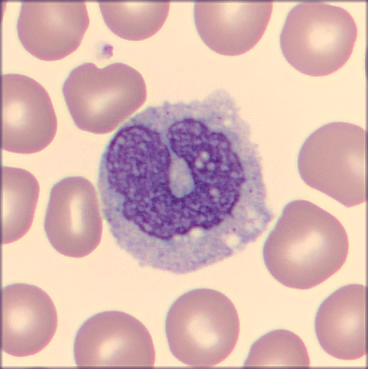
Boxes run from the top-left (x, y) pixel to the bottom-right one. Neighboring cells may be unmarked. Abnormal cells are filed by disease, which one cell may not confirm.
Blood smear, cell morphology.
Monocyte: (95, 96) to (270, 277)